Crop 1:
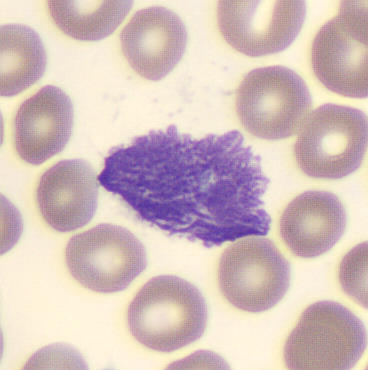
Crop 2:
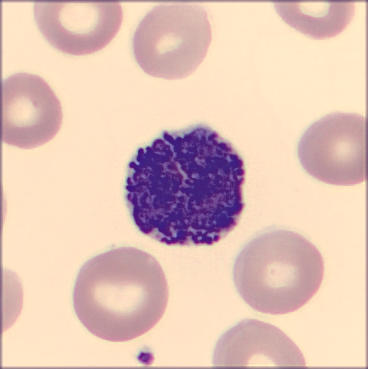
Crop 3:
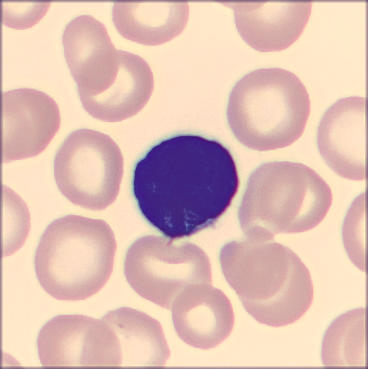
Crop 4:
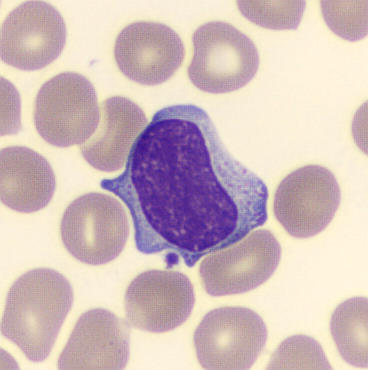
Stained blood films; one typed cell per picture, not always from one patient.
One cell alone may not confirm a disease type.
Crop 1: lysed cell
Crop 2: basophil
Crop 3: Sézary cell
Crop 4: hyperbasophilic/activated lymphocyte